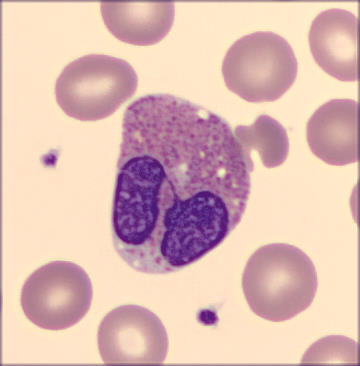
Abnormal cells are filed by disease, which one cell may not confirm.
Peripheral blood smear.
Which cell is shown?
Eosinophil.